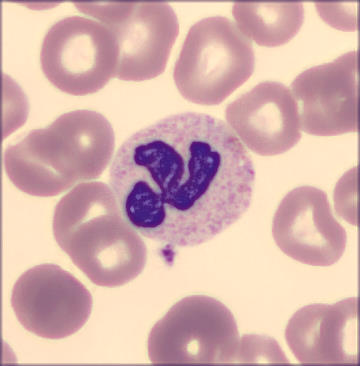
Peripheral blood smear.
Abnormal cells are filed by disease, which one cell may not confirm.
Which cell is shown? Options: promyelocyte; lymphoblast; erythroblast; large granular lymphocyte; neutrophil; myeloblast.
The cell is a neutrophil.